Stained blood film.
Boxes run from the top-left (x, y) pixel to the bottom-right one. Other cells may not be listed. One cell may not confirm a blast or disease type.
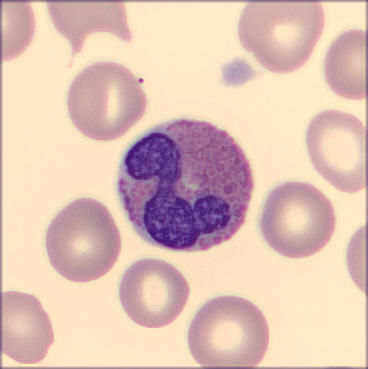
(115, 116) to (255, 254): eosinophil